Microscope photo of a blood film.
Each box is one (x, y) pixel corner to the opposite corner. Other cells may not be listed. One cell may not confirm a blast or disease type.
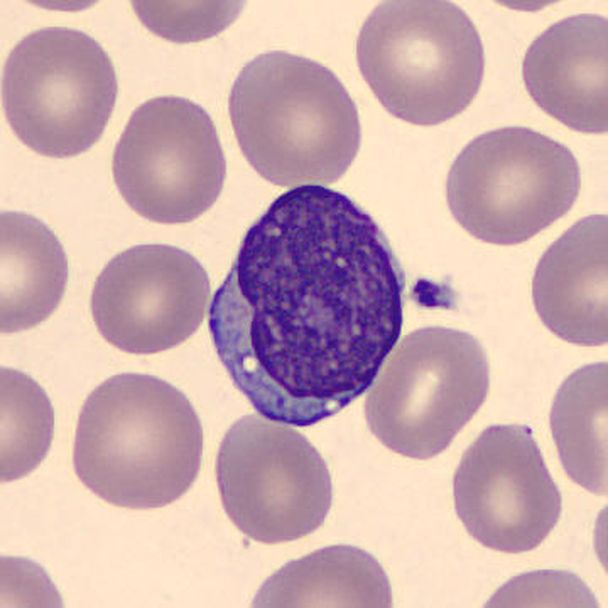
Lymphocyte: (209, 183) to (407, 427)